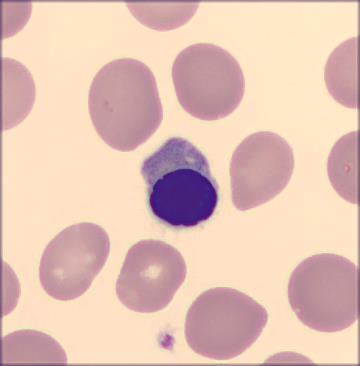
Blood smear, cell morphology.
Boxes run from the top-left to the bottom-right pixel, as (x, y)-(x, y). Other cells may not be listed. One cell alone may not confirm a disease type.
(140, 134)-(218, 229): erythroblast